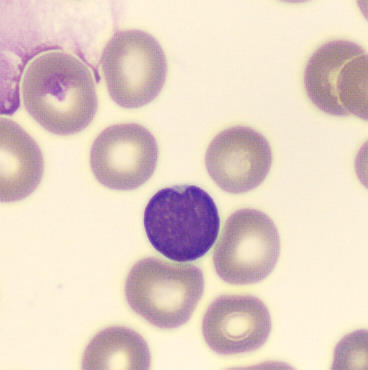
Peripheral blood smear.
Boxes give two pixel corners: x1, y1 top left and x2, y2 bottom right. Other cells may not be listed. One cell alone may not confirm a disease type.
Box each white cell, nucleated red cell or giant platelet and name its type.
Follicular lymphoma cell: x1=141 y1=179 x2=221 y2=260